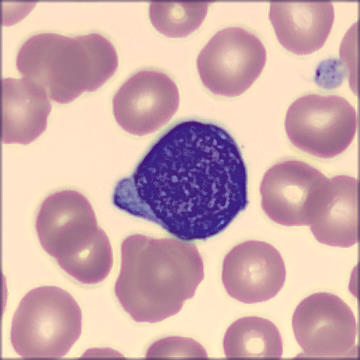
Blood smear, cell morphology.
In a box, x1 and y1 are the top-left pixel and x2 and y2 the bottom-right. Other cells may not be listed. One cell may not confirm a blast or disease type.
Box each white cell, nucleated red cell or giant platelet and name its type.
Lymphoblast: x1=113 y1=116 x2=252 y2=240